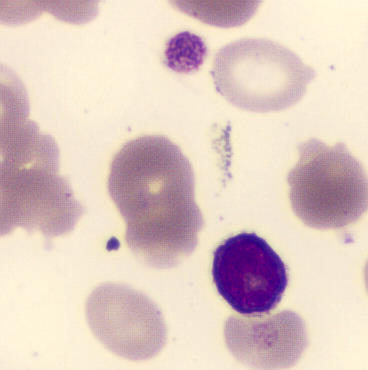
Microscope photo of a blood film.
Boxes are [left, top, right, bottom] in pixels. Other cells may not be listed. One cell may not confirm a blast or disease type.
Giant platelet: [140, 13, 222, 99]